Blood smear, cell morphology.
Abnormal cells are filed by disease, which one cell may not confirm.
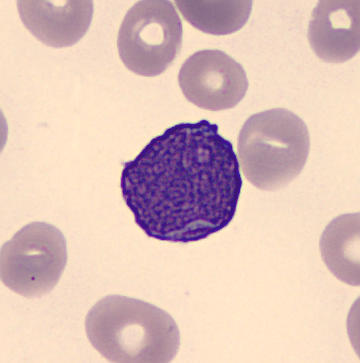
Cell type: acute promyelocytic leukemia (AML-M3) cell.